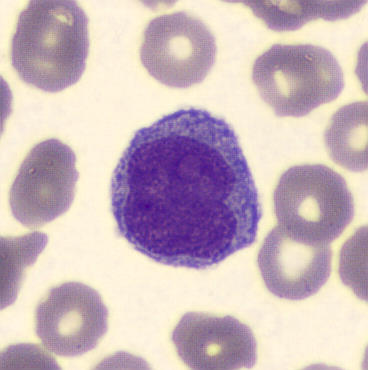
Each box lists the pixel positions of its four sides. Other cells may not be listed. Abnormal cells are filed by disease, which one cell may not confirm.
Blood smear, cell morphology.
Monoblast: left=105, top=105, right=264, bottom=272